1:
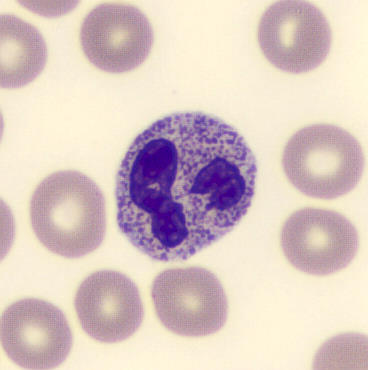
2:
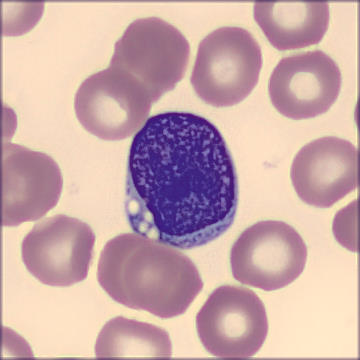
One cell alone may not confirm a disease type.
Separate pictures from peripheral blood smears.
1: neutrophil
2: undifferentiated blast